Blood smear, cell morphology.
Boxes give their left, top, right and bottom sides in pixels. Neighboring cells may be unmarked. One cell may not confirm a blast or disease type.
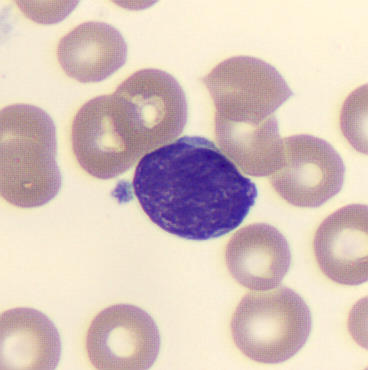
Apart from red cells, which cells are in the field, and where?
Lymphoblast: left=131, top=134, right=259, bottom=243